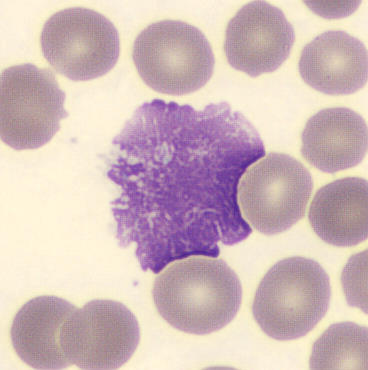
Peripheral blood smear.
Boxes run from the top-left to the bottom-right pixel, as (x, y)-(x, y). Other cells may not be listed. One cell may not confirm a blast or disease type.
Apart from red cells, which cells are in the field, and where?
Lysed cell: (103, 96)-(265, 277)